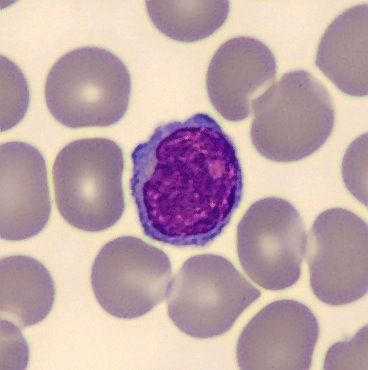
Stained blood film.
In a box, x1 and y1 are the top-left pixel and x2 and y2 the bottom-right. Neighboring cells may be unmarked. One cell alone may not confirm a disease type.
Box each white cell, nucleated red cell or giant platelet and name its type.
Lymphocyte: x1=128 y1=110 x2=245 y2=249